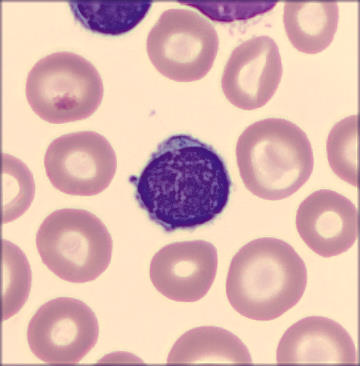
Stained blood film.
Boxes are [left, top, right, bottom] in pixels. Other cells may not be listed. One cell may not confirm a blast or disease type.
Chronic lymphocytic leukemia cell: [134, 132, 231, 233]